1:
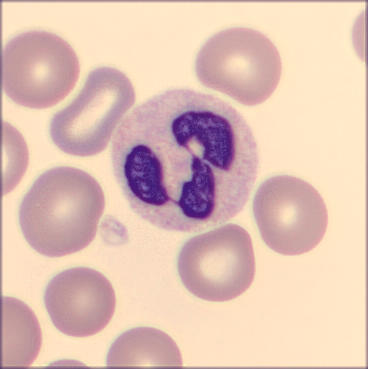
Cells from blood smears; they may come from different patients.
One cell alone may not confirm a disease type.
Neutrophil.
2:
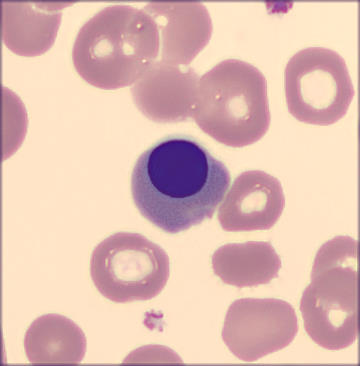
Erythroblast.